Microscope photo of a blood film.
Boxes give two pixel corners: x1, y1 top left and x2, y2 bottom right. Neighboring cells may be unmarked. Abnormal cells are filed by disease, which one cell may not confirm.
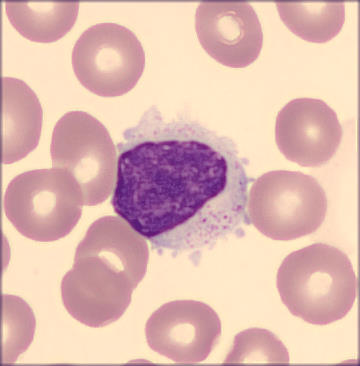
x1=110 y1=111 x2=247 y2=258: large granular lymphocyte